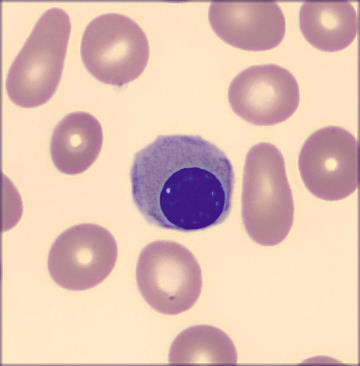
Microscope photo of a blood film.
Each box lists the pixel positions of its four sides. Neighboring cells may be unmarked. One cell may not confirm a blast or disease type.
left=128, top=132, right=235, bottom=232: erythroblast